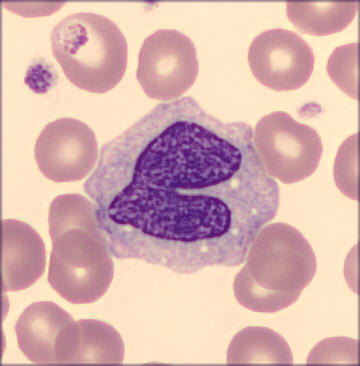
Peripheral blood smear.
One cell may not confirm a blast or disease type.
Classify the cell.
Monocyte.